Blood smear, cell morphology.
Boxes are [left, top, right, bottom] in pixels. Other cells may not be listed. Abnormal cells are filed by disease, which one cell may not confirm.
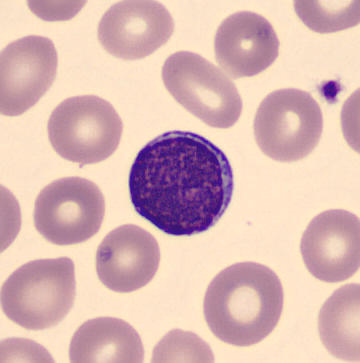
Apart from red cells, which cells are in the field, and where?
Chronic lymphocytic leukemia cell: [125, 128, 236, 236]